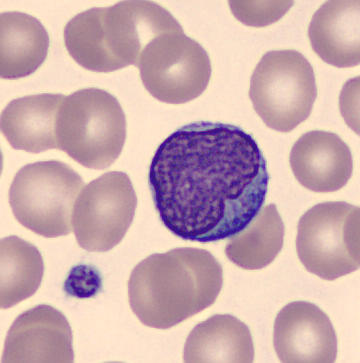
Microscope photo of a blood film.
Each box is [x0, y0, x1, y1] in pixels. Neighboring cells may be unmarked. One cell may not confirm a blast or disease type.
[146, 117, 271, 245]: hyperbasophilic/activated lymphocyte